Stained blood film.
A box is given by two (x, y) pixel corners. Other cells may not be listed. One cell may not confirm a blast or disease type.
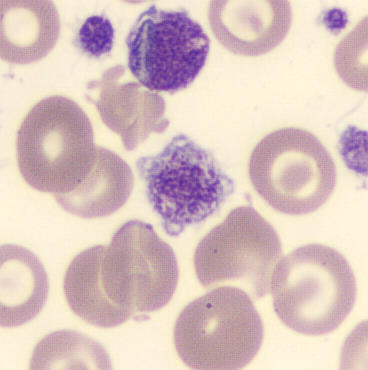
(141, 134)-(233, 235): giant platelet